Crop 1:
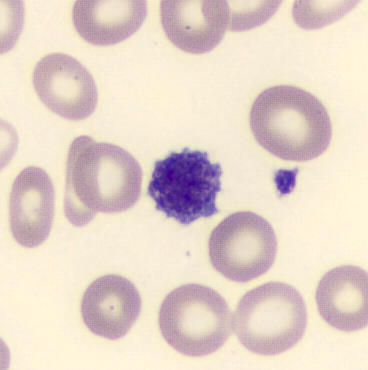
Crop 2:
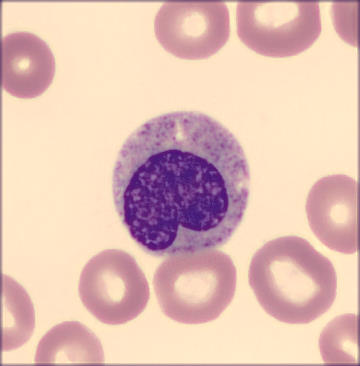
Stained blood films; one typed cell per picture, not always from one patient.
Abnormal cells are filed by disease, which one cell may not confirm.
Crop 1: giant platelet
Crop 2: metamyelocyte